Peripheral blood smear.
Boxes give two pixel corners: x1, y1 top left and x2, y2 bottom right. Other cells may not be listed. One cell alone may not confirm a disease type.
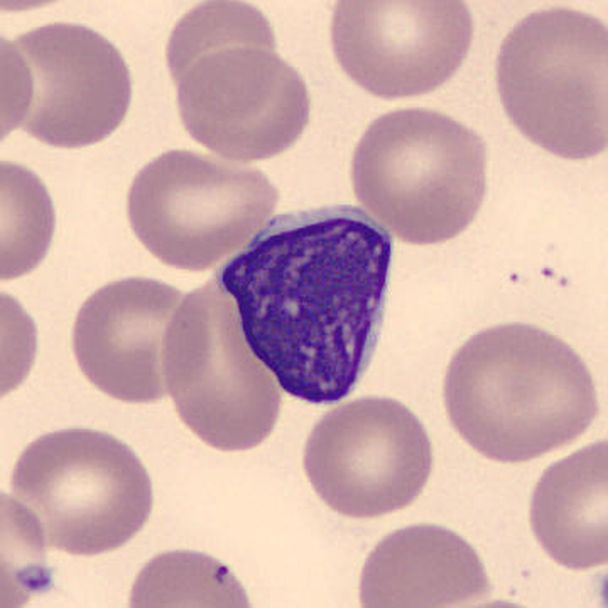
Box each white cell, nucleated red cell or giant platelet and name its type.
Chronic lymphocytic leukemia cell: x1=218 y1=204 x2=395 y2=404